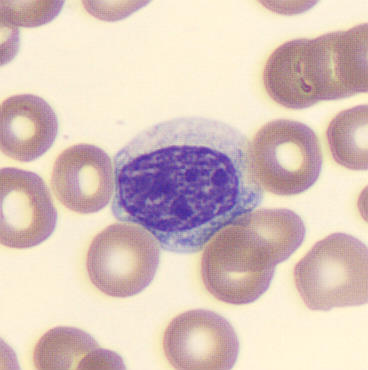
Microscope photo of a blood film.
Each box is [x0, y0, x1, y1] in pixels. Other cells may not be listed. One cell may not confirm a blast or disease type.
Myelocyte: [108, 107, 258, 255]